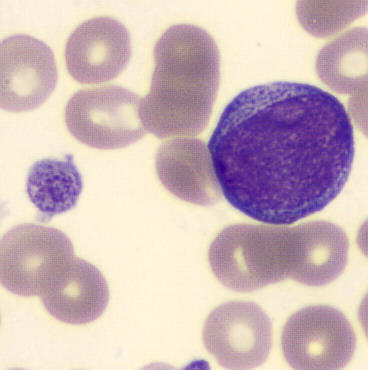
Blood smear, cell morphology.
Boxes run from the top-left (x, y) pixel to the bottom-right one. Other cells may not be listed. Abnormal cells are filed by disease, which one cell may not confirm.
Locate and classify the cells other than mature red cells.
Myeloblast: (207, 79) to (356, 226)